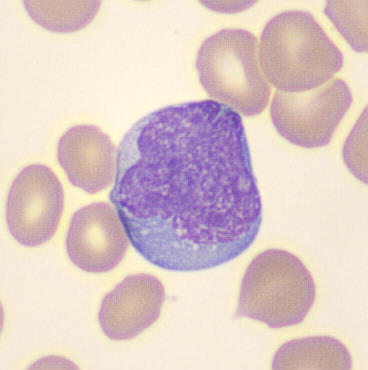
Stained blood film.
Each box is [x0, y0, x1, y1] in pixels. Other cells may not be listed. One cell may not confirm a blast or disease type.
Undifferentiated blast: [107, 98, 266, 274]